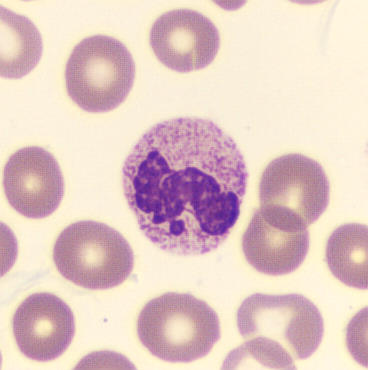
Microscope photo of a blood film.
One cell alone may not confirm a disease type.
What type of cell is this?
This is a neutrophil.